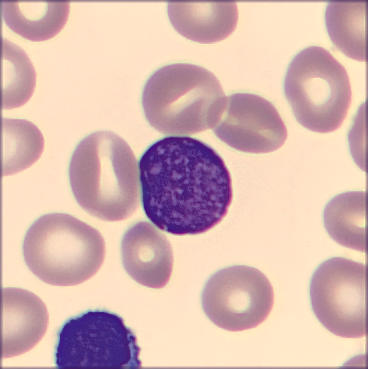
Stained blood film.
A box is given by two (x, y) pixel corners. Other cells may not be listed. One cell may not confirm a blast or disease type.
Lymphoblast: (50, 307)-(145, 368)
Lymphoblast: (137, 134)-(233, 237)